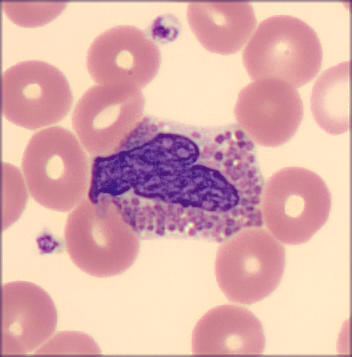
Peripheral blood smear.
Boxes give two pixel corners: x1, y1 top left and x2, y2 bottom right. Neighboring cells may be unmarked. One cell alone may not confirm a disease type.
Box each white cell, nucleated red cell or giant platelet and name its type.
Eosinophil: x1=88 y1=114 x2=261 y2=245